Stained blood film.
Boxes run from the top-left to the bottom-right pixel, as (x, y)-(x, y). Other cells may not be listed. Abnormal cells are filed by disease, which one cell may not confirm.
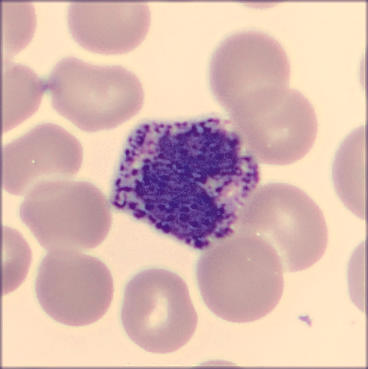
Basophil: (108, 114)-(256, 249)